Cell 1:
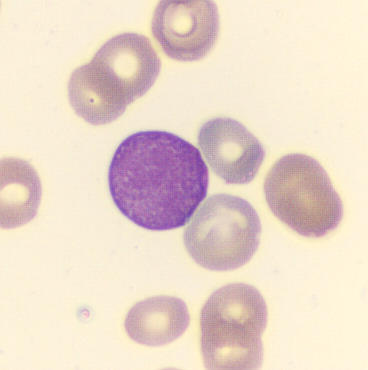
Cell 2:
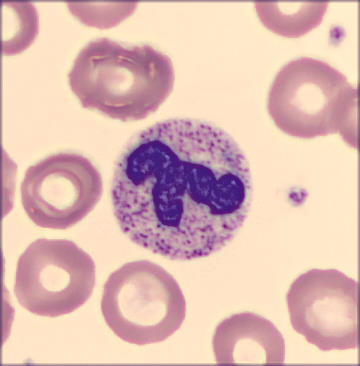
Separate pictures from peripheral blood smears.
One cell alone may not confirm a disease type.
Cell 1: lymphoblast
Cell 2: neutrophil